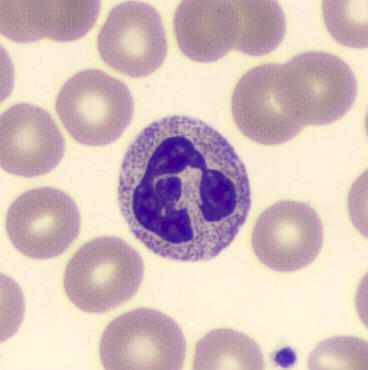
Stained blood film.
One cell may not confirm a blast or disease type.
Cell type: neutrophil.